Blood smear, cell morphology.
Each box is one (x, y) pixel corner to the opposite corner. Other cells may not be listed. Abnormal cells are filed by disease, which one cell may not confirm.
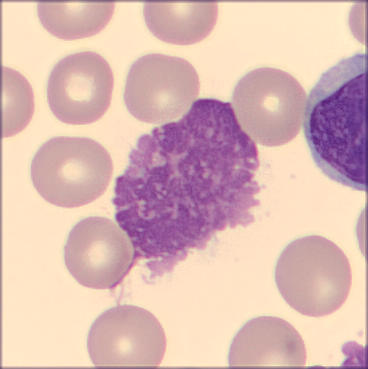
Lysed cell: (111, 100) to (260, 276)
Chronic lymphocytic leukemia cell: (294, 51) to (368, 181)